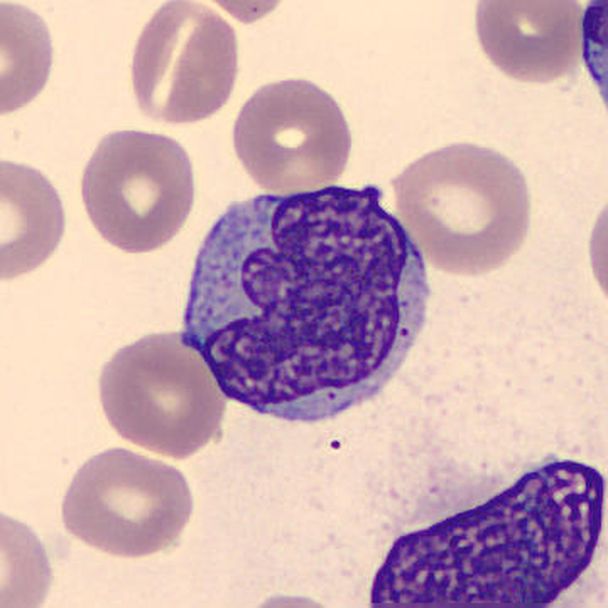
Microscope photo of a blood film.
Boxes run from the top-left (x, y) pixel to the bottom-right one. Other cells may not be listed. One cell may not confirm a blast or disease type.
Monoblast: (181, 179) to (432, 424)
Lysed cell: (359, 420) to (595, 608)